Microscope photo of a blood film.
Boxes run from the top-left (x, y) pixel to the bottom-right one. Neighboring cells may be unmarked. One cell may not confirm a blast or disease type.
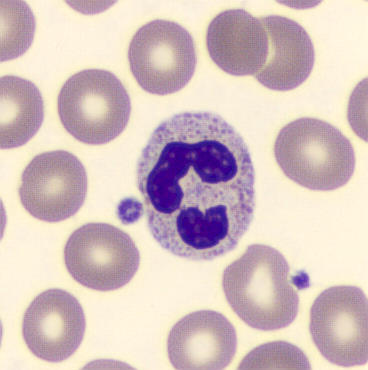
Neutrophil: (135, 108) to (258, 263)